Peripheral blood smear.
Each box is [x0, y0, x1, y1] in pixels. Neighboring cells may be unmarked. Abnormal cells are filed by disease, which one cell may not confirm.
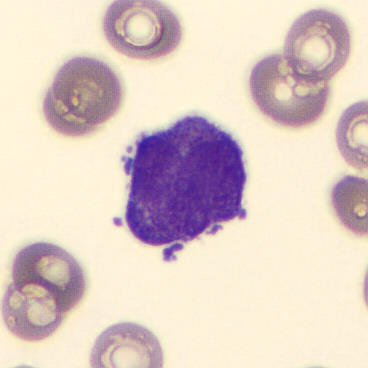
Acute promyelocytic leukemia (AML-M3) cell: [120, 106, 252, 252]